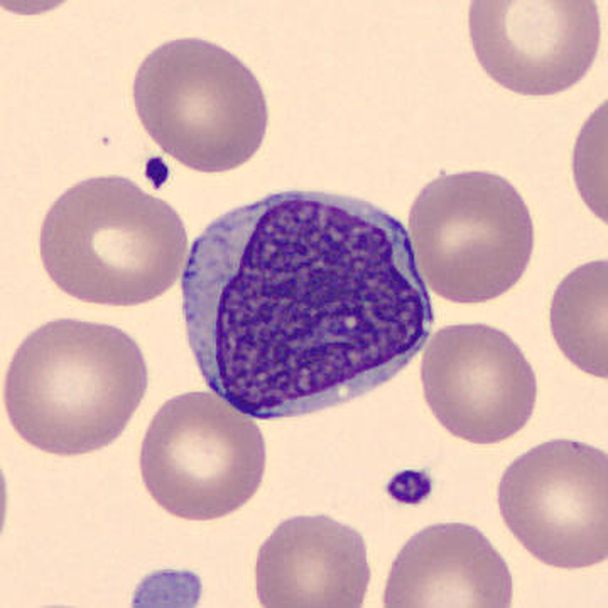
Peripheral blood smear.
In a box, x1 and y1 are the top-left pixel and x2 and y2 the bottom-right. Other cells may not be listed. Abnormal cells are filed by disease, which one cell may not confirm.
Lymphocyte: x1=179 y1=188 x2=435 y2=424